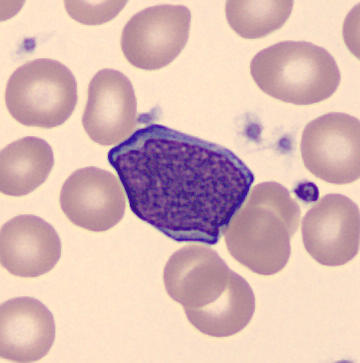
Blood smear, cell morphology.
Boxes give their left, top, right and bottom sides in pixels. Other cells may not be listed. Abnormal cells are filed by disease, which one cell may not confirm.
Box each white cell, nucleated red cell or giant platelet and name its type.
Hyperbasophilic/activated lymphocyte: left=106, top=122, right=254, bottom=246